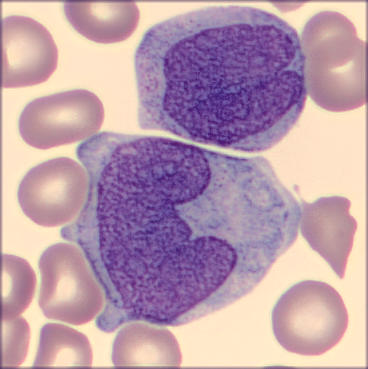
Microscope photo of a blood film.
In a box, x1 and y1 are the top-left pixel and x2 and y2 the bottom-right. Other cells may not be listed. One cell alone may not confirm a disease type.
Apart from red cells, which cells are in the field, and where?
Monoblast: x1=74 y1=130 x2=298 y2=329
Monoblast: x1=132 y1=5 x2=308 y2=156